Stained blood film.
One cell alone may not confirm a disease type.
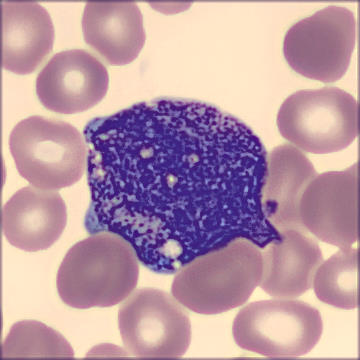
Promyelocyte.